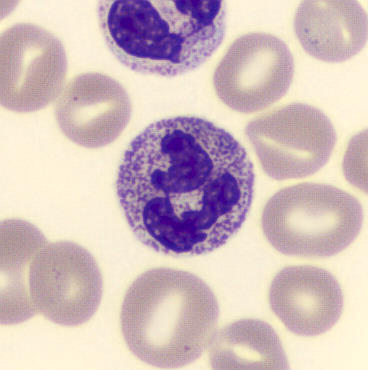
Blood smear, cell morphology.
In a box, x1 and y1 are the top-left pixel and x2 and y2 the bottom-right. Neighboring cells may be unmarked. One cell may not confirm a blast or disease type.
x1=113 y1=113 x2=258 y2=261: neutrophil